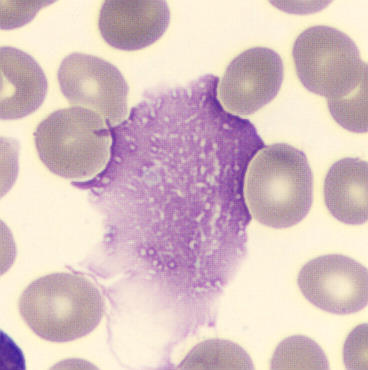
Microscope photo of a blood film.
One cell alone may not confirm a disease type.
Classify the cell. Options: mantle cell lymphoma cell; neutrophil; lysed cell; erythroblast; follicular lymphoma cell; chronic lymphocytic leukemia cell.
Lysed cell.